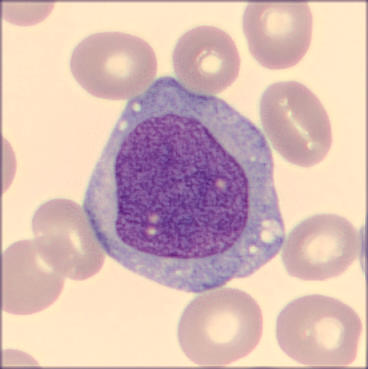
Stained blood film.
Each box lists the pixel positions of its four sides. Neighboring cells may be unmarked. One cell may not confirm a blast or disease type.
Monoblast: left=82, top=72, right=281, bottom=294